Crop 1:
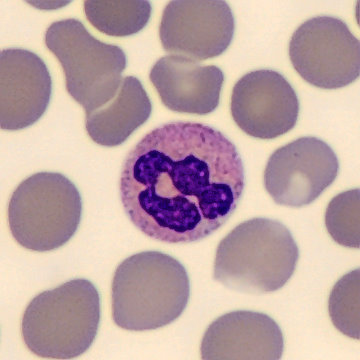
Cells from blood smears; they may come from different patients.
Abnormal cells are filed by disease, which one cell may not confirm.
Neutrophil.
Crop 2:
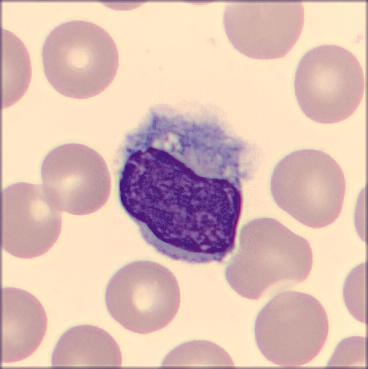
Chronic lymphocytic leukemia cell.
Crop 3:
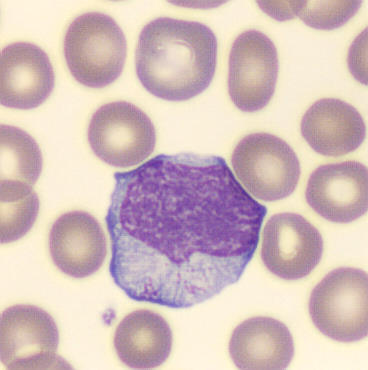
Hyperbasophilic/activated lymphocyte.